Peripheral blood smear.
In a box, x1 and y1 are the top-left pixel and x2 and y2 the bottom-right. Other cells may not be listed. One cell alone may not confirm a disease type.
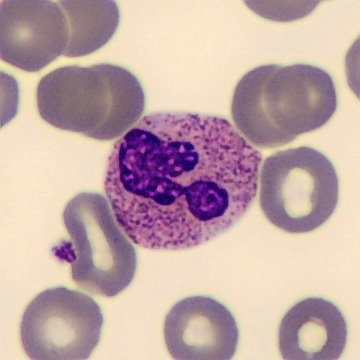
x1=102 y1=105 x2=261 y2=252: neutrophil